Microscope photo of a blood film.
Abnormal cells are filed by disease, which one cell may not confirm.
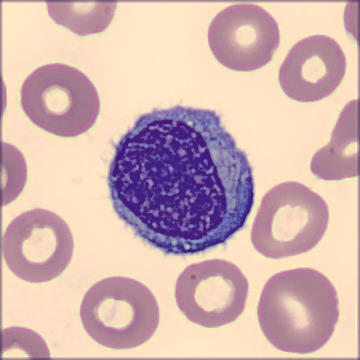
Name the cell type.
The cell is a mantle cell lymphoma cell.